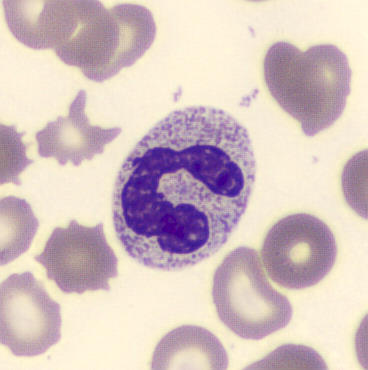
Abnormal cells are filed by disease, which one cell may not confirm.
Peripheral blood smear.
Neutrophil.